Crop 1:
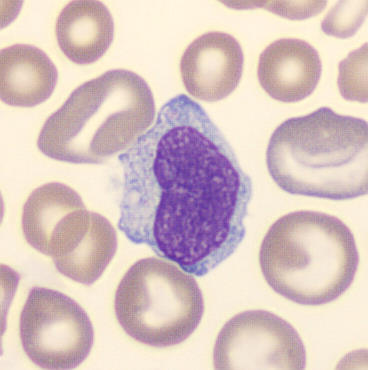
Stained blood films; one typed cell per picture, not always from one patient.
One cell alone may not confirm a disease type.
Hyperbasophilic/activated lymphocyte.
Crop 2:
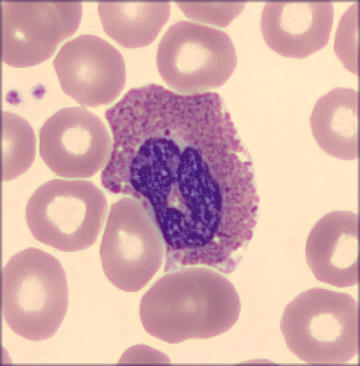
Eosinophil.
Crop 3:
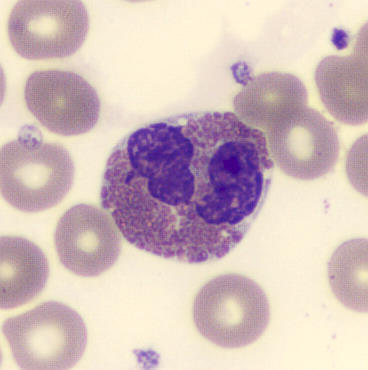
Eosinophil.